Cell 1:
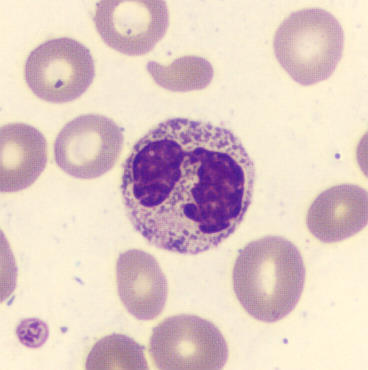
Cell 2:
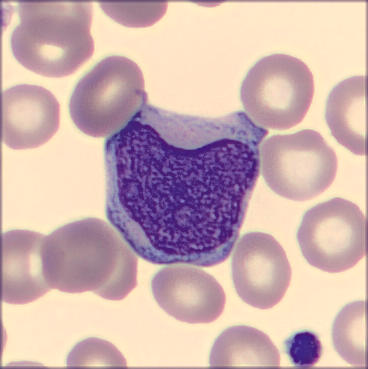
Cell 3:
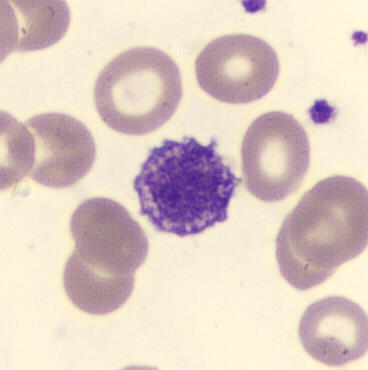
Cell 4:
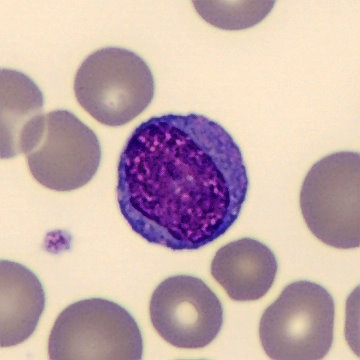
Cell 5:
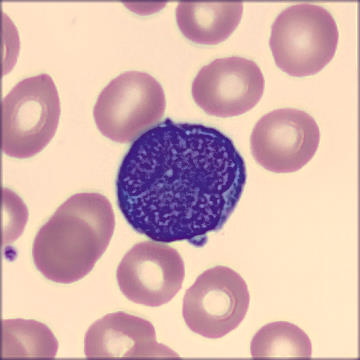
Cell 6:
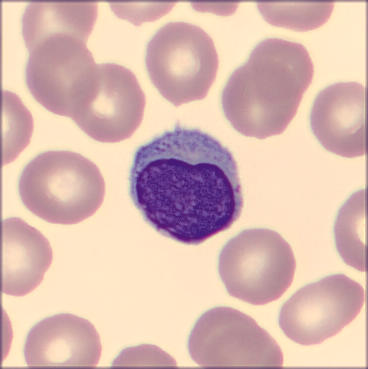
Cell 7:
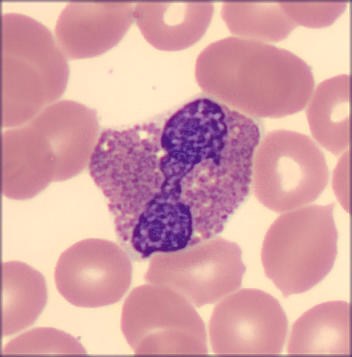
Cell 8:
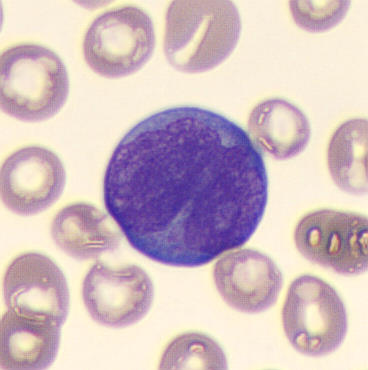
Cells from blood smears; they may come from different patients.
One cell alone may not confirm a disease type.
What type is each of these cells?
Cell 1: neutrophil
Cell 2: myeloblast
Cell 3: giant platelet
Cell 4: hyperbasophilic/activated lymphocyte
Cell 5: acute promyelocytic leukemia (AML-M3) cell
Cell 6: large granular lymphocyte
Cell 7: eosinophil
Cell 8: acute promyelocytic leukemia (AML-M3) cell